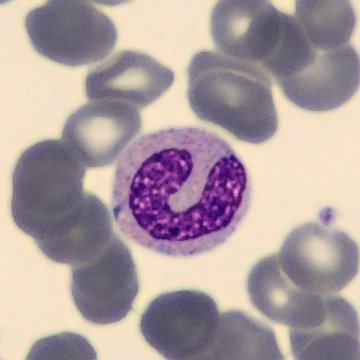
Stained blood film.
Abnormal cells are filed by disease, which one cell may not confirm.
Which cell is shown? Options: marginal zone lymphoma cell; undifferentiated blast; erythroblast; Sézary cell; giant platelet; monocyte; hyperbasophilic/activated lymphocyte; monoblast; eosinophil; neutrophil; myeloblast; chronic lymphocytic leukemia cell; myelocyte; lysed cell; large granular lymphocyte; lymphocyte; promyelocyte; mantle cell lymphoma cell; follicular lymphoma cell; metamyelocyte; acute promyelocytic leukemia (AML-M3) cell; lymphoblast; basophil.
This is a neutrophil.